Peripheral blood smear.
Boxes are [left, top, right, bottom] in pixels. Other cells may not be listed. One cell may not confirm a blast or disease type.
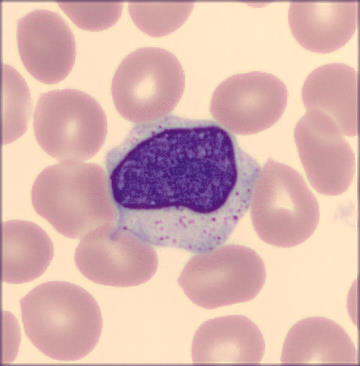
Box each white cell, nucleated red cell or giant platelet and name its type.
Large granular lymphocyte: [105, 113, 256, 256]